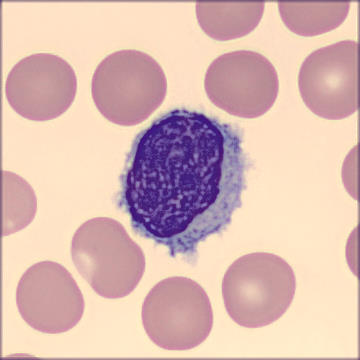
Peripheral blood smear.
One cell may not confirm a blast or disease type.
Classified as a chronic lymphocytic leukemia cell.